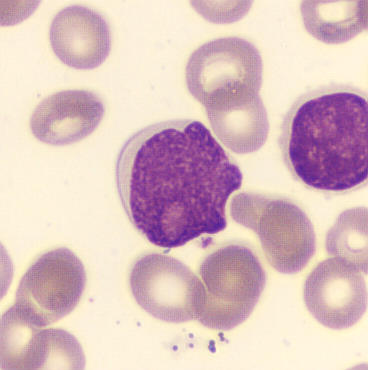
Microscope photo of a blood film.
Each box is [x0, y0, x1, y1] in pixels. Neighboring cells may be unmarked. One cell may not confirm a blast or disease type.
[116, 118, 241, 249]: lymphoblast
[277, 79, 364, 185]: lymphocyte